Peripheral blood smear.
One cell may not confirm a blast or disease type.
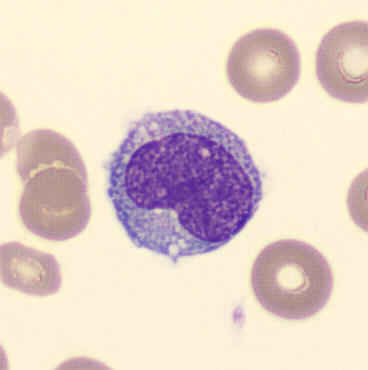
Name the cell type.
Monocyte.